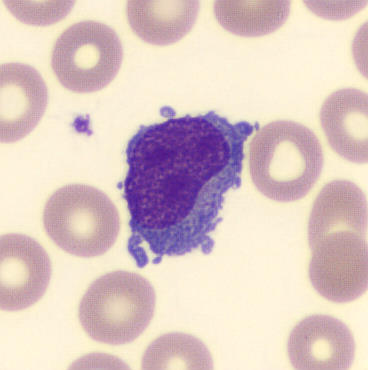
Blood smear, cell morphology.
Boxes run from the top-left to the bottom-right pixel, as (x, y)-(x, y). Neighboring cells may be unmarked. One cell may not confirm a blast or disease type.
(118, 108)-(253, 265): hyperbasophilic/activated lymphocyte